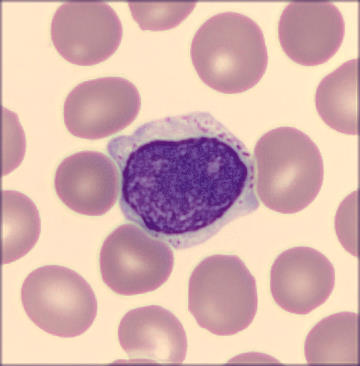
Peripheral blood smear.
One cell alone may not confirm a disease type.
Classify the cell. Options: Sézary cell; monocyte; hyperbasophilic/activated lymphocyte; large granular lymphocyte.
This is a large granular lymphocyte.